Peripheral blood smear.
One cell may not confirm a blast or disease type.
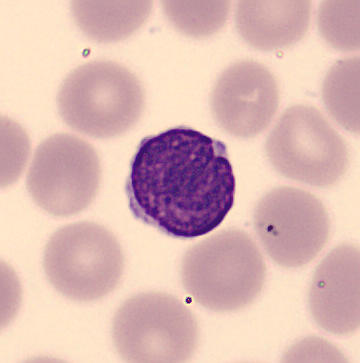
This is a Sézary cell.